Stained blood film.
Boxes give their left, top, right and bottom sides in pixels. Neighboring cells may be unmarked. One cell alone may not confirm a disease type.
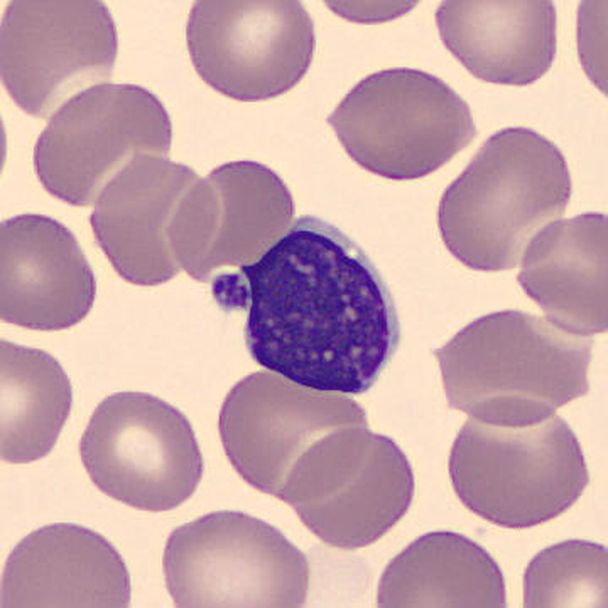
Chronic lymphocytic leukemia cell: left=242, top=212, right=400, bottom=399